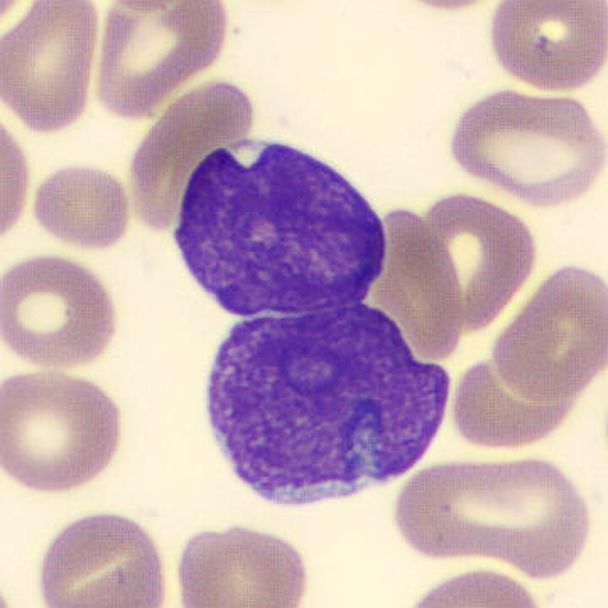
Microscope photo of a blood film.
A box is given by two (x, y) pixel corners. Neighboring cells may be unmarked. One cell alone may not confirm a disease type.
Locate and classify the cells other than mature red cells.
Myeloblast: (172, 132)-(388, 323)
Myeloblast: (199, 298)-(449, 510)